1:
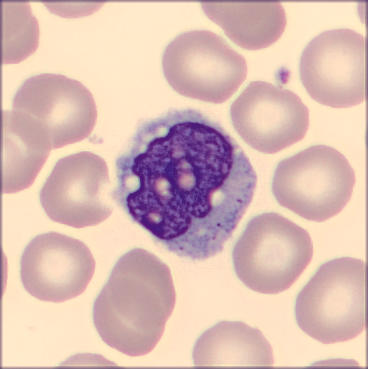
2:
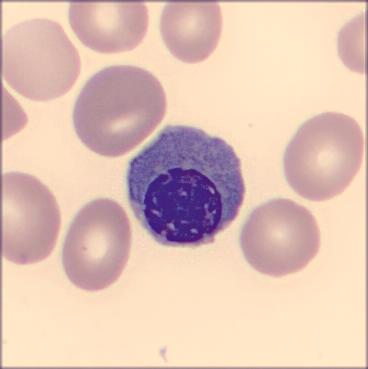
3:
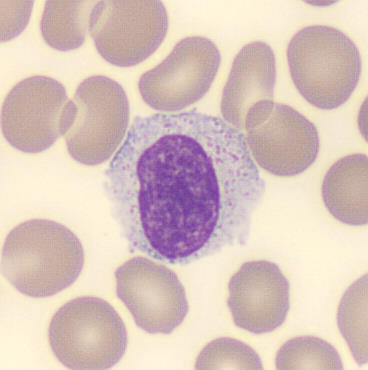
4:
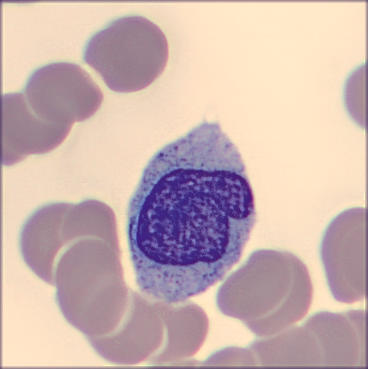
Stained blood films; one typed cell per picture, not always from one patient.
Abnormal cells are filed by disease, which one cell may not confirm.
1: monocyte
2: erythroblast
3: large granular lymphocyte
4: monocyte